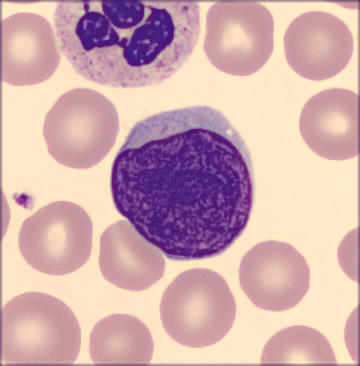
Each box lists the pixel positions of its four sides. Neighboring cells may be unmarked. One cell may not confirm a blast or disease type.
Microscope photo of a blood film.
Neutrophil: left=52, top=0, right=196, bottom=69
Sézary cell: left=108, top=106, right=256, bottom=260